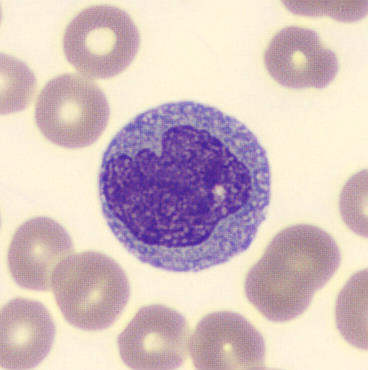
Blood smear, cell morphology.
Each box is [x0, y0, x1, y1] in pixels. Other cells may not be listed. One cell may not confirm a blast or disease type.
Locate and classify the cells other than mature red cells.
Monocyte: [94, 97, 275, 275]